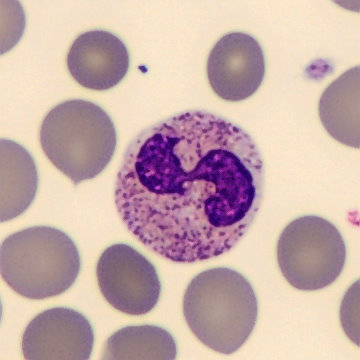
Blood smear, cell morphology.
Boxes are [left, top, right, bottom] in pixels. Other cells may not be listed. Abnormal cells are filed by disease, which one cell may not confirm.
[111, 107, 269, 265]: neutrophil